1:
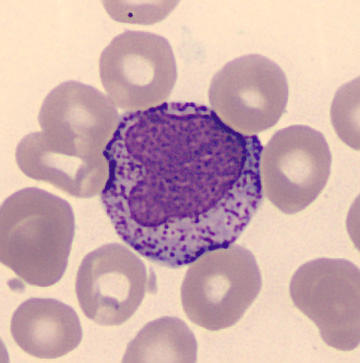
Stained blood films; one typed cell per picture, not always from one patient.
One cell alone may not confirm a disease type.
Myelocyte.
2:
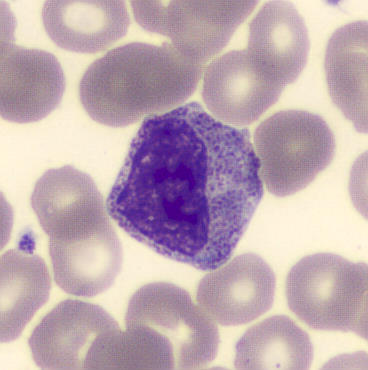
Myelocyte.
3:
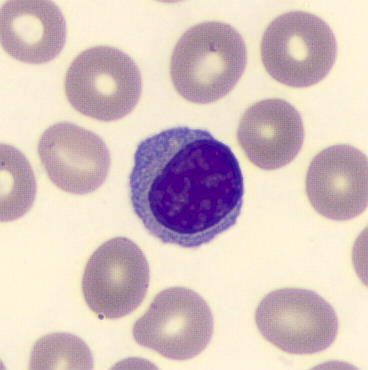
Lymphocyte.
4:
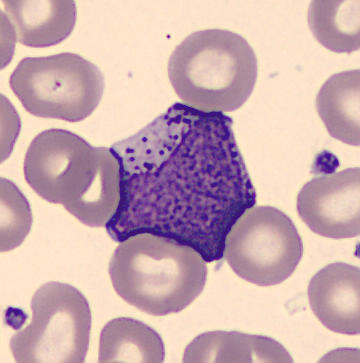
Large granular lymphocyte.